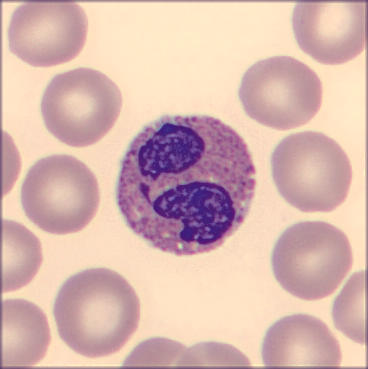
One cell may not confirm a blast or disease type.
Stained blood film.
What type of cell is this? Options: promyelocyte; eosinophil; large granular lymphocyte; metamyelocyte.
Eosinophil.